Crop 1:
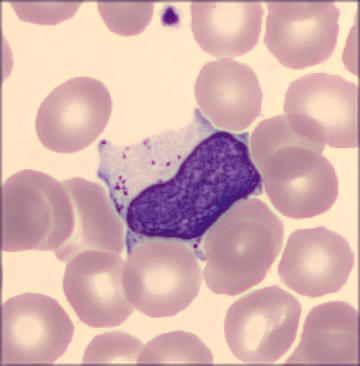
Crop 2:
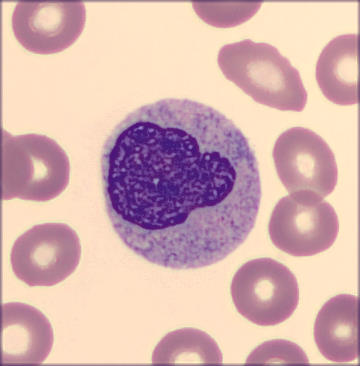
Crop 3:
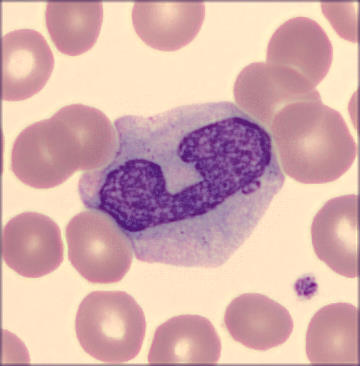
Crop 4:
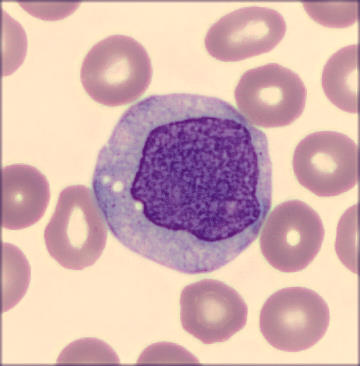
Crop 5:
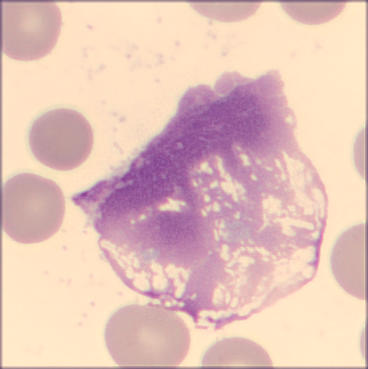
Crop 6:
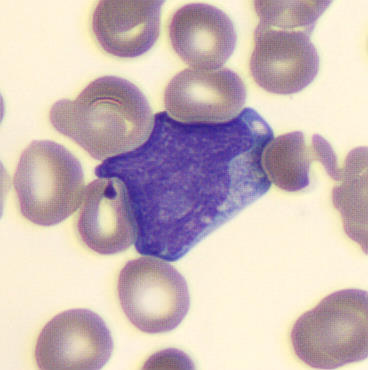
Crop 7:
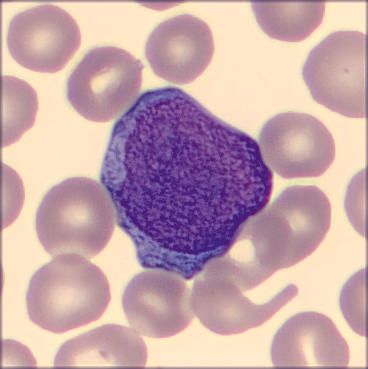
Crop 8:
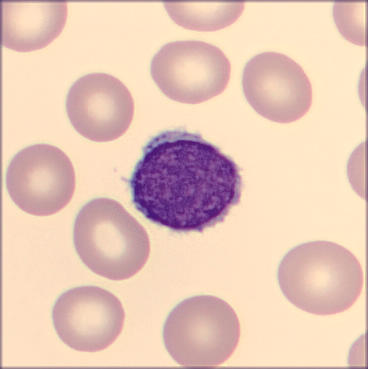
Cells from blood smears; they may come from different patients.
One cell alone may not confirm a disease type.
Crop 1: large granular lymphocyte
Crop 2: monocyte
Crop 3: monocyte
Crop 4: monocyte
Crop 5: lysed cell
Crop 6: myeloblast
Crop 7: myeloblast
Crop 8: marginal zone lymphoma cell